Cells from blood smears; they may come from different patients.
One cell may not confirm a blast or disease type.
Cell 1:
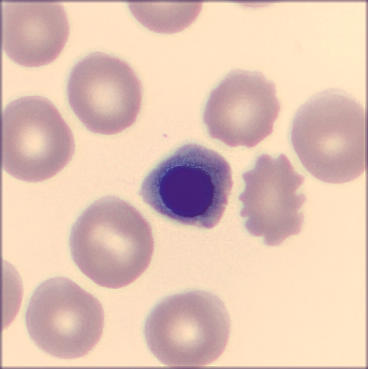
Erythroblast.
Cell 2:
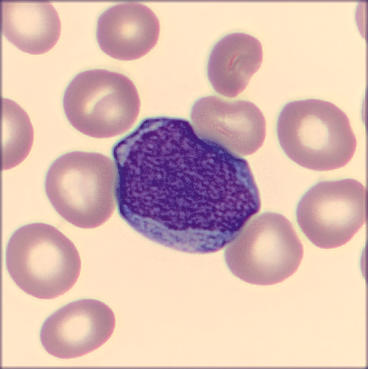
Myeloblast.
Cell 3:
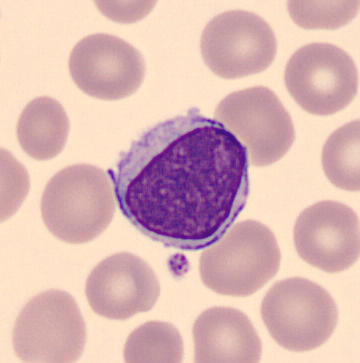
Marginal zone lymphoma cell.